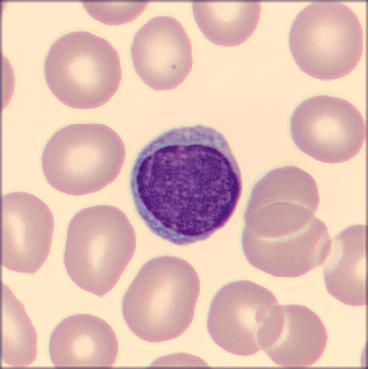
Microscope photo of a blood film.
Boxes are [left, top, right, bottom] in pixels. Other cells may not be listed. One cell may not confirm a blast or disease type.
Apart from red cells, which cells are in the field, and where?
Lymphocyte: [129, 123, 242, 246]